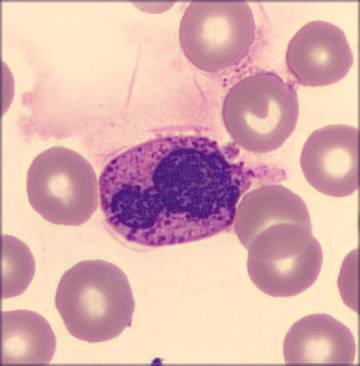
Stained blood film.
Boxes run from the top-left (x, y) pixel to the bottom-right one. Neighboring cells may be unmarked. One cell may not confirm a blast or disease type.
Basophil: (95, 127) to (247, 250)